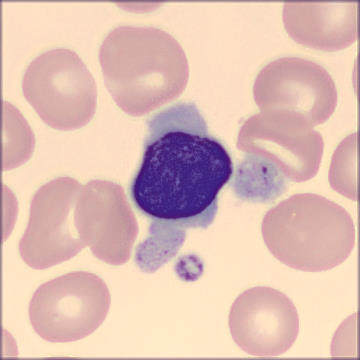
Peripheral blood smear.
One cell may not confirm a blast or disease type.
Classified as a large granular lymphocyte.